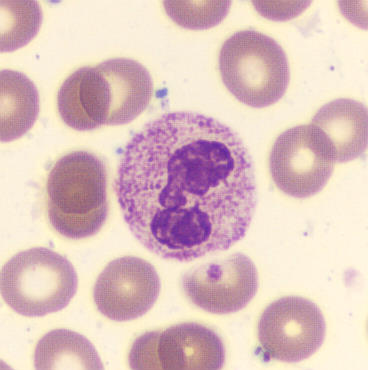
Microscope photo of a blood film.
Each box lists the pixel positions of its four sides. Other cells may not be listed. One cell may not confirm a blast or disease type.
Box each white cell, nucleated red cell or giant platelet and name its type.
Neutrophil: left=113, top=108, right=260, bottom=263